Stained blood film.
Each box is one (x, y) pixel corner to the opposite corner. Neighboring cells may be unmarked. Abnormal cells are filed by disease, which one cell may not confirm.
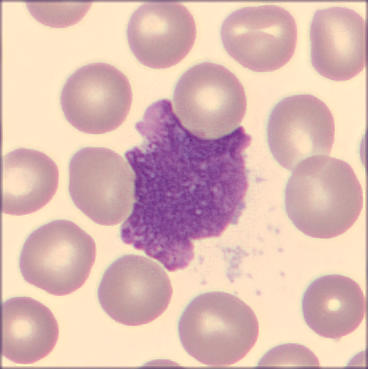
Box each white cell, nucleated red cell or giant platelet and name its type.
Lysed cell: (117, 101) to (251, 269)